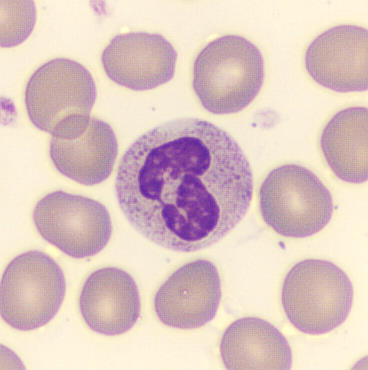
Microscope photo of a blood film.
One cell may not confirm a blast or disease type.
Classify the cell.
This is a neutrophil.